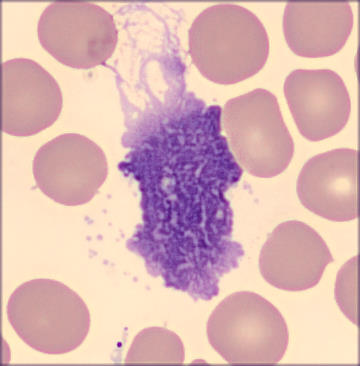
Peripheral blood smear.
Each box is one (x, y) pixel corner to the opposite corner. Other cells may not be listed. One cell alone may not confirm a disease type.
Lysed cell: (118, 91) to (245, 304)